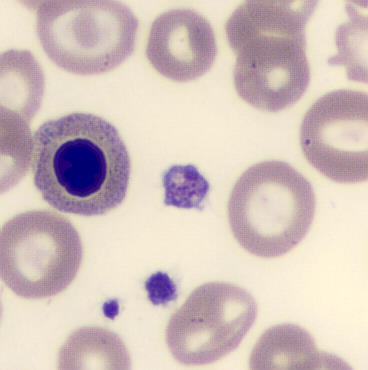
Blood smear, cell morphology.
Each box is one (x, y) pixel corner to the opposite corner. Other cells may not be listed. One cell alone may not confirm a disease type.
Giant platelet: (132, 137) to (231, 246)